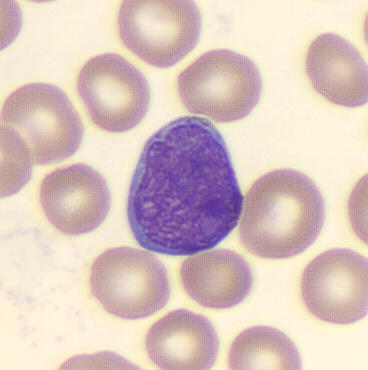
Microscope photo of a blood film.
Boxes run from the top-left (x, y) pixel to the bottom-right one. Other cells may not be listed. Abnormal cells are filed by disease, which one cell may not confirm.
(125, 114) to (245, 257): lymphoblast